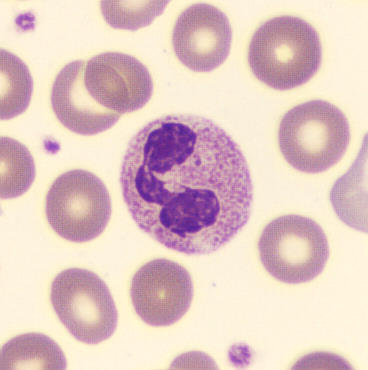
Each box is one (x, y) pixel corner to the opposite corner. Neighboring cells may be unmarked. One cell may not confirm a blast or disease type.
Microscope photo of a blood film.
Neutrophil: (118, 109) to (257, 258)